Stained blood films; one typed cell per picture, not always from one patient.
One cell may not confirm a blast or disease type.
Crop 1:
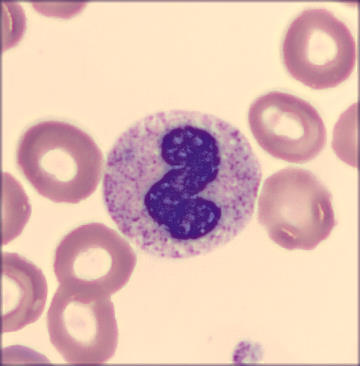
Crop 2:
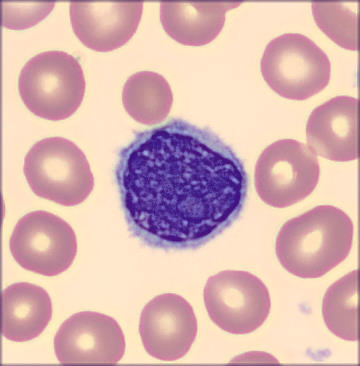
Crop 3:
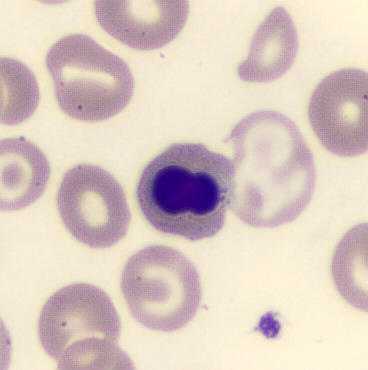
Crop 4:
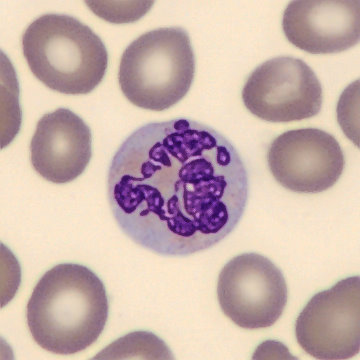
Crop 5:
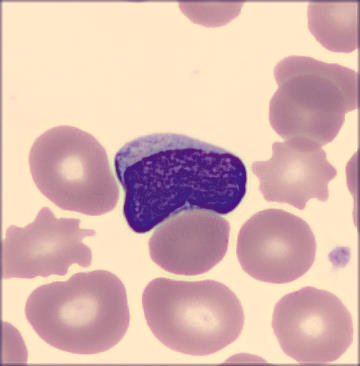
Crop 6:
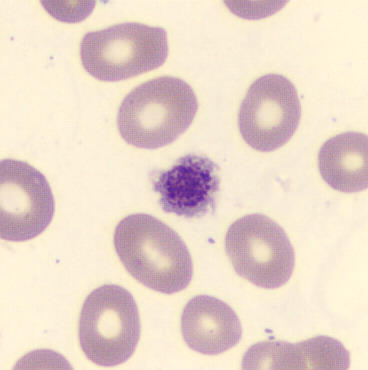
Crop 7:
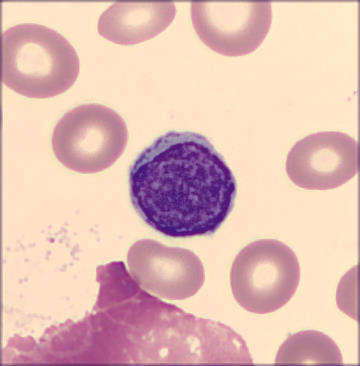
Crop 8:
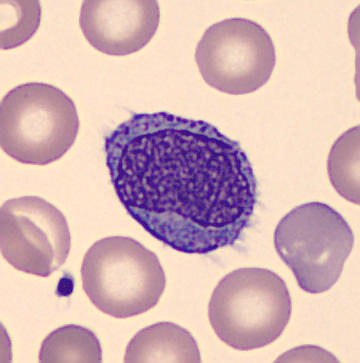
Crop 1: neutrophil
Crop 2: marginal zone lymphoma cell
Crop 3: erythroblast
Crop 4: neutrophil
Crop 5: follicular lymphoma cell
Crop 6: giant platelet
Crop 7: chronic lymphocytic leukemia cell
Crop 8: myelocyte